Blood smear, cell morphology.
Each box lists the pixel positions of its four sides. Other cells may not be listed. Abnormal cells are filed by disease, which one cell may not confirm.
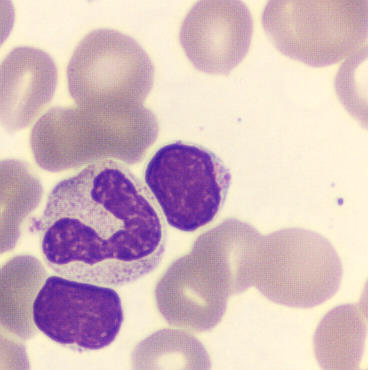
left=2, top=156, right=174, bottom=275: neutrophil
left=34, top=271, right=124, bottom=352: follicular lymphoma cell
left=142, top=139, right=232, bottom=231: follicular lymphoma cell
3 cells are marked: follicular lymphoma cell (2) and neutrophil (1).